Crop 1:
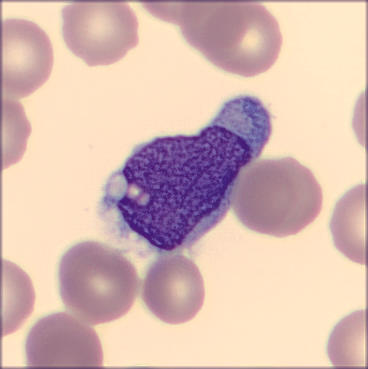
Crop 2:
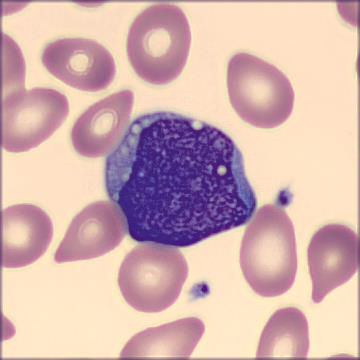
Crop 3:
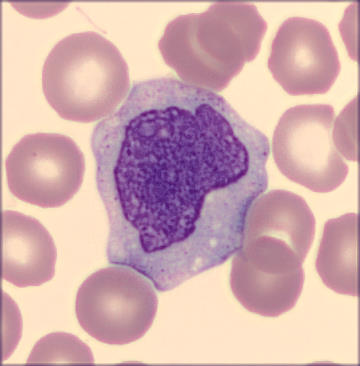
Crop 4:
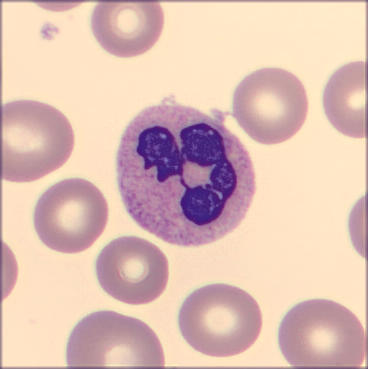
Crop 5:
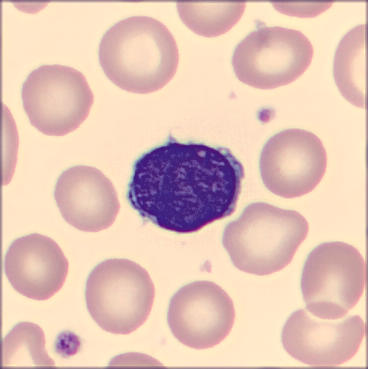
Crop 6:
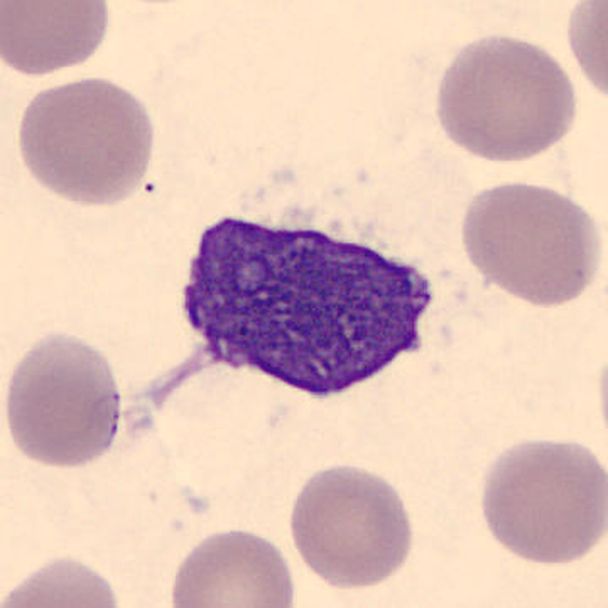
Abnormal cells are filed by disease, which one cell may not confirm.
Separate pictures from peripheral blood smears.
Crop 1: monocyte
Crop 2: undifferentiated blast
Crop 3: monocyte
Crop 4: neutrophil
Crop 5: Sézary cell
Crop 6: lysed cell